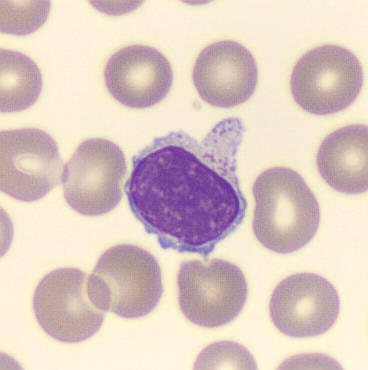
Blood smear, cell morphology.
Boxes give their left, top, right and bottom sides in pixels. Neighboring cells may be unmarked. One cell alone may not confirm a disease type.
Large granular lymphocyte: left=124, top=127, right=247, bottom=258